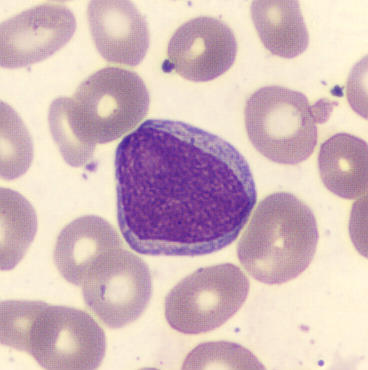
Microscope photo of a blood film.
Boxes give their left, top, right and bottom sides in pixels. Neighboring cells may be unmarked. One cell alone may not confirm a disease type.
left=111, top=118, right=258, bottom=260: myeloblast